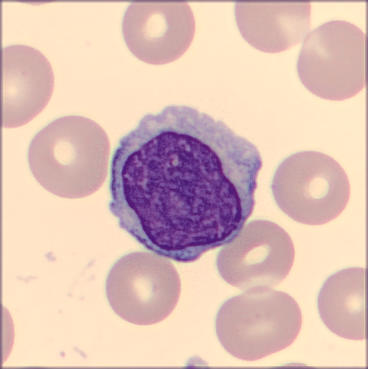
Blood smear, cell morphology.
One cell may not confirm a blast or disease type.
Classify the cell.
This is a chronic lymphocytic leukemia cell.